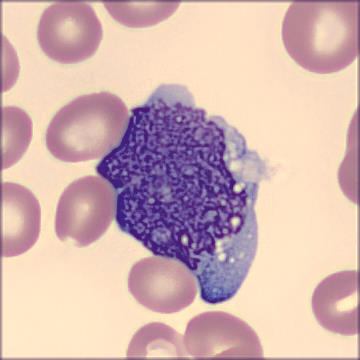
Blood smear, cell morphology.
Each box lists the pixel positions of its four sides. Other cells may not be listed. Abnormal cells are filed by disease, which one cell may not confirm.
Undifferentiated blast: left=95, top=82, right=266, bottom=304